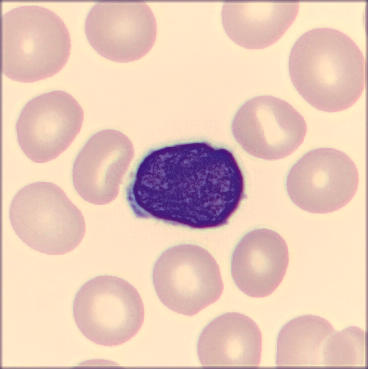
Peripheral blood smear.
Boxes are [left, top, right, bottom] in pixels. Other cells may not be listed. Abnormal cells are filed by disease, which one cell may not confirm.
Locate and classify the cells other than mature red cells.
Sézary cell: [124, 136, 246, 230]